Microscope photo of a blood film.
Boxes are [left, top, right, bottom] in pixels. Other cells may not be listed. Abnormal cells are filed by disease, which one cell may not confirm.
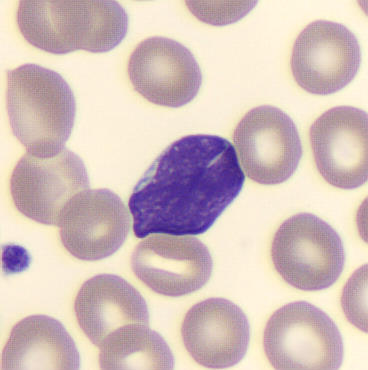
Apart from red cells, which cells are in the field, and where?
Follicular lymphoma cell: [125, 129, 246, 245]